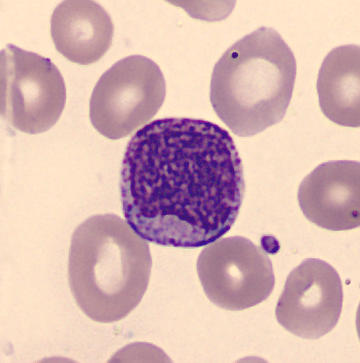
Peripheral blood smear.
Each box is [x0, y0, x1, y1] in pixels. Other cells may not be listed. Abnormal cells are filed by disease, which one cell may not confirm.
[118, 114, 246, 249]: myelocyte